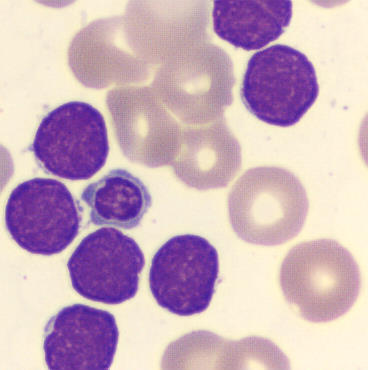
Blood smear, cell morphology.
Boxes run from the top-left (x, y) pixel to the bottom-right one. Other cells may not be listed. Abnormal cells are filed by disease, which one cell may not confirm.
(3, 174) to (68, 275): follicular lymphoma cell
(29, 99) to (112, 180): follicular lymphoma cell
(39, 302) to (122, 369): follicular lymphoma cell
(66, 227) to (144, 304): follicular lymphoma cell
(88, 166) to (158, 221): erythroblast
(147, 233) to (223, 315): follicular lymphoma cell
(229, 32) to (326, 129): follicular lymphoma cell
7 cells are marked: follicular lymphoma cell (6) and erythroblast (1).